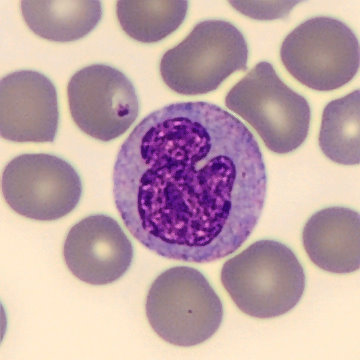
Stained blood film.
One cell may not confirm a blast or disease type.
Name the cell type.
Monocyte.